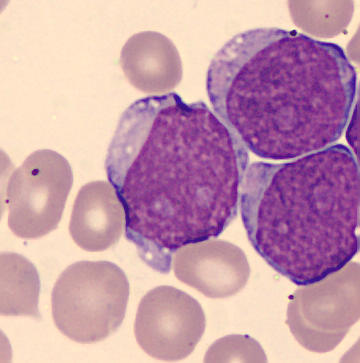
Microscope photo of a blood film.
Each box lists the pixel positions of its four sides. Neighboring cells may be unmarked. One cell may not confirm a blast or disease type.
Myeloblast: left=102, top=90, right=246, bottom=274
Myeloblast: left=201, top=15, right=359, bottom=227
Myeloblast: left=239, top=142, right=359, bottom=283
3 cells are marked: myeloblast (3).